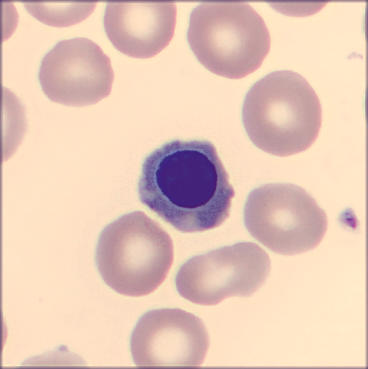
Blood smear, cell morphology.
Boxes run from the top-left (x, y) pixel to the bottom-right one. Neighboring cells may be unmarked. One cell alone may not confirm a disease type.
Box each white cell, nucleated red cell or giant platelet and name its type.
Erythroblast: (136, 134) to (233, 232)